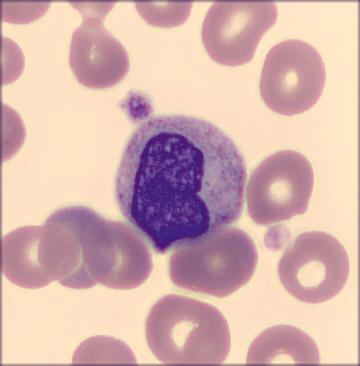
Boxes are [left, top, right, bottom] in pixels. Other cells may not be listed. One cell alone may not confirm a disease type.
Microscope photo of a blood film.
Metamyelocyte: [112, 114, 246, 254]